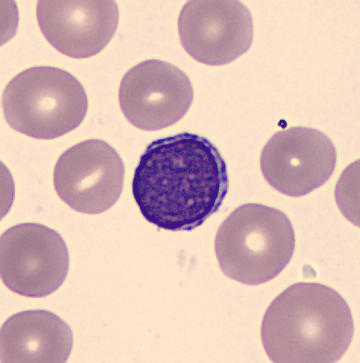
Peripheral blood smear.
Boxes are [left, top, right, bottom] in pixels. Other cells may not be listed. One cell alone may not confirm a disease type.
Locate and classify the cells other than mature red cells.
Chronic lymphocytic leukemia cell: [129, 131, 229, 232]